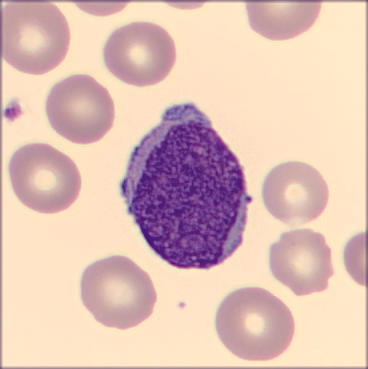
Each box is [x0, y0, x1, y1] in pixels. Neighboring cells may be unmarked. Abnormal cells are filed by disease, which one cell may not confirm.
Blood smear, cell morphology.
Myeloblast: [118, 103, 252, 270]